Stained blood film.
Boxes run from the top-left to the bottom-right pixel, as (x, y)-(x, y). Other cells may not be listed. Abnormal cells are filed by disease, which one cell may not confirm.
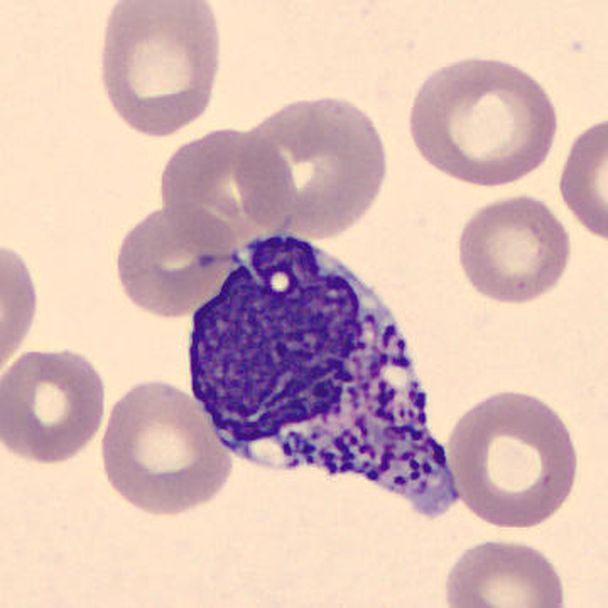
Large granular lymphocyte: (190, 229)-(454, 510)